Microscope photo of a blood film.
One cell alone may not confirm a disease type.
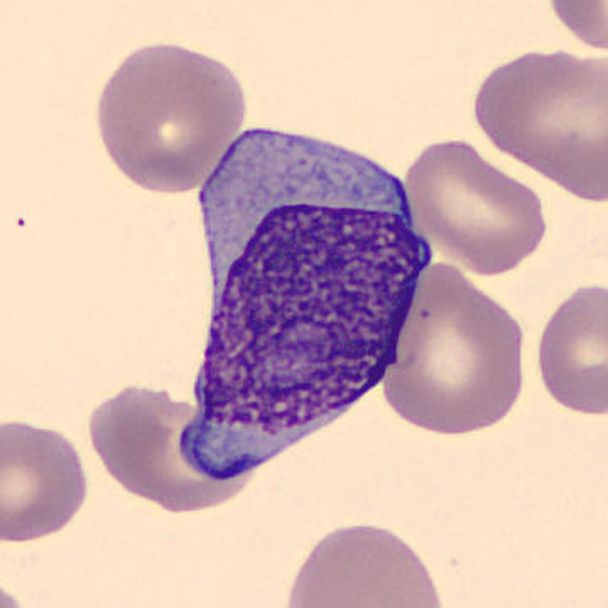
Myeloblast.